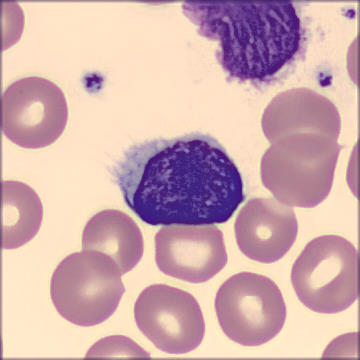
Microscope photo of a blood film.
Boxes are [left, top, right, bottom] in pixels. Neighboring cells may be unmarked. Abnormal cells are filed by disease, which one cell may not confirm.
[115, 130, 246, 226]: chronic lymphocytic leukemia cell